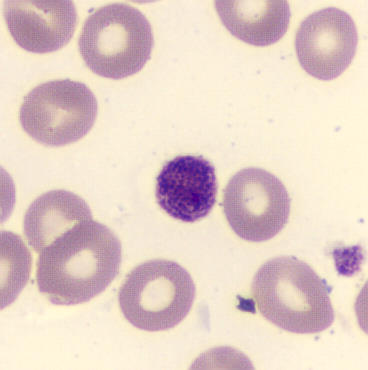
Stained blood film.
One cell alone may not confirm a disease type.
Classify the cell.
The cell is a giant platelet.